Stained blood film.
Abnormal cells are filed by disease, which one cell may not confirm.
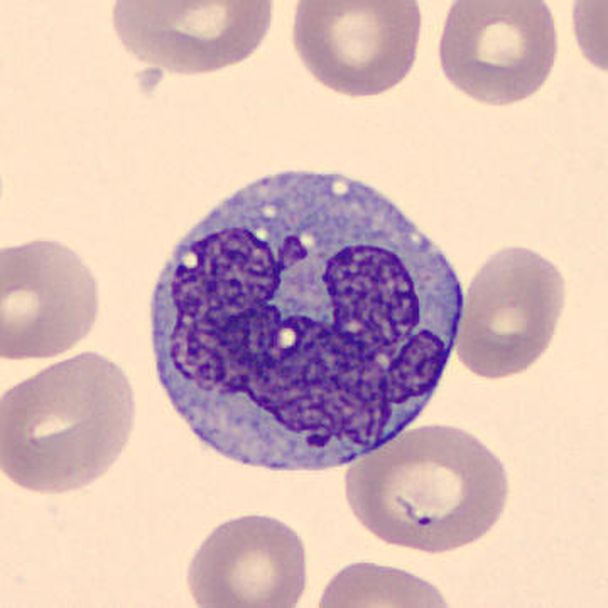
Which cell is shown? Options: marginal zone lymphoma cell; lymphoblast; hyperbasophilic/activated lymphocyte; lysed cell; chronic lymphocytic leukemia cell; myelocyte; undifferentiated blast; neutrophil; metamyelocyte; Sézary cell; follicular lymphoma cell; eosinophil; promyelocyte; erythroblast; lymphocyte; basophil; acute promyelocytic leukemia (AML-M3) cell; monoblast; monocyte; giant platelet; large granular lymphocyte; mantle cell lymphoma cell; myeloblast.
Monocyte.